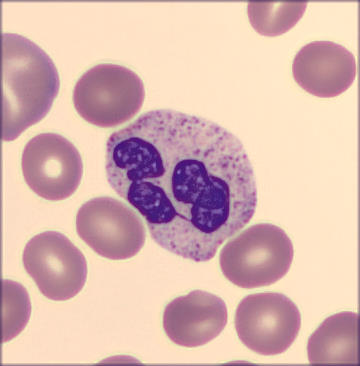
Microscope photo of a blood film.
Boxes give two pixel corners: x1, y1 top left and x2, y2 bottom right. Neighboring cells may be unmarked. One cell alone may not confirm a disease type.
x1=104 y1=107 x2=256 y2=264: neutrophil